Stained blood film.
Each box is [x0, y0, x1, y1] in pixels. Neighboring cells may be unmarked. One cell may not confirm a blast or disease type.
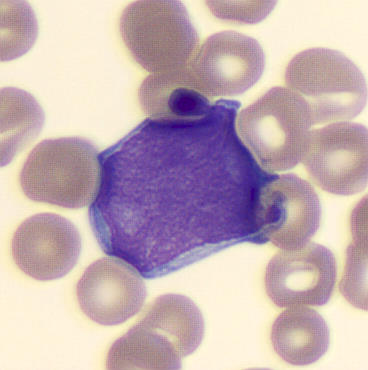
Undifferentiated blast: [85, 86, 286, 279]